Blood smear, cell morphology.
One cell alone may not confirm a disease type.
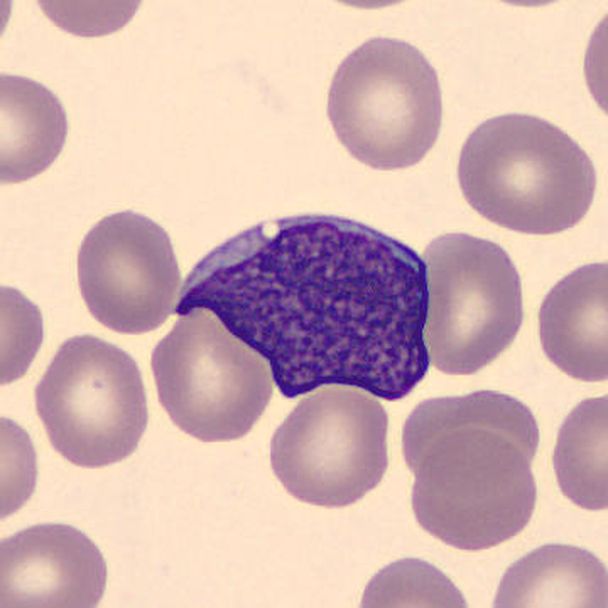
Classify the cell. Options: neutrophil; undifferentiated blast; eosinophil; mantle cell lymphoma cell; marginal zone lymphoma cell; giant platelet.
This is an undifferentiated blast.